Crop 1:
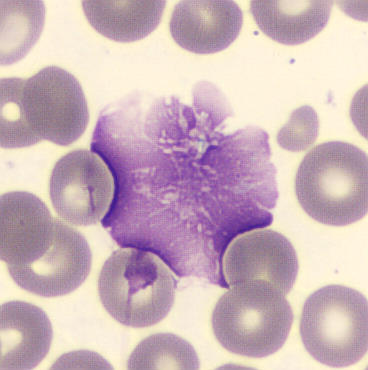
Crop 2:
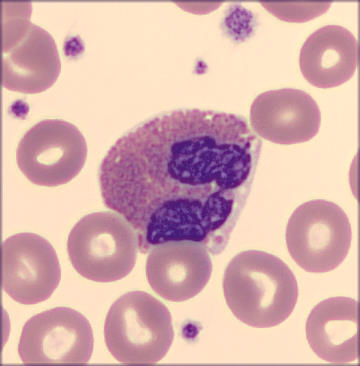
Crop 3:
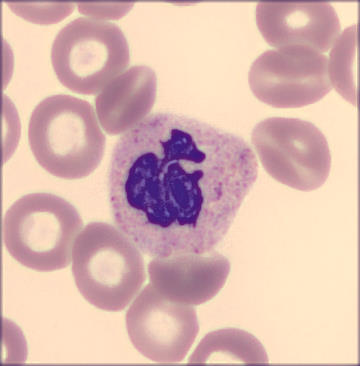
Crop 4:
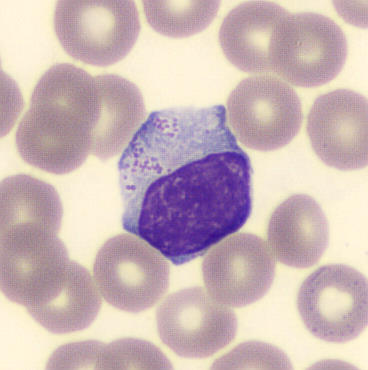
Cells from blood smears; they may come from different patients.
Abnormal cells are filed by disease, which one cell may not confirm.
Crop 1: lysed cell
Crop 2: eosinophil
Crop 3: neutrophil
Crop 4: large granular lymphocyte